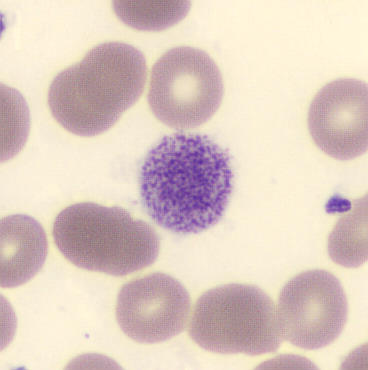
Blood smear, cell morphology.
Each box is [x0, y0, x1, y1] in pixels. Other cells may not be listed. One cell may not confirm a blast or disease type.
[137, 130, 236, 236]: giant platelet